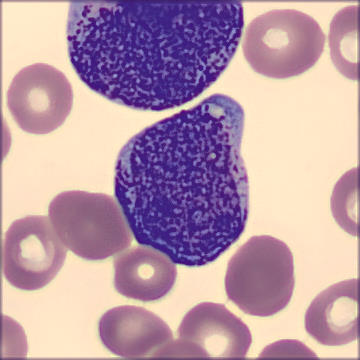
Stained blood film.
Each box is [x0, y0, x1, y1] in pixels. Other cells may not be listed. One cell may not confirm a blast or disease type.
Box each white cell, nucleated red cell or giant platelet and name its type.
Acute promyelocytic leukemia (AML-M3) cell: [55, 0, 256, 102]
Acute promyelocytic leukemia (AML-M3) cell: [113, 97, 253, 267]